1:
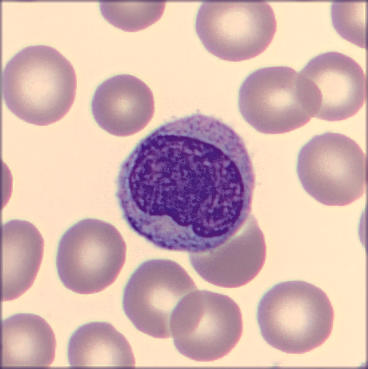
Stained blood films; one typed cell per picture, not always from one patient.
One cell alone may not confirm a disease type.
Monocyte.
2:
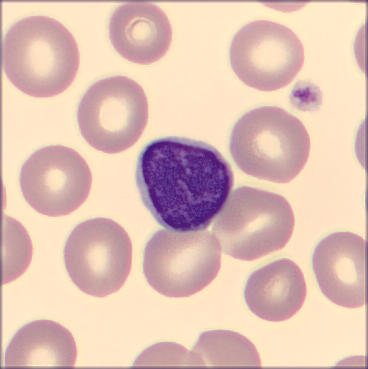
Chronic lymphocytic leukemia cell.